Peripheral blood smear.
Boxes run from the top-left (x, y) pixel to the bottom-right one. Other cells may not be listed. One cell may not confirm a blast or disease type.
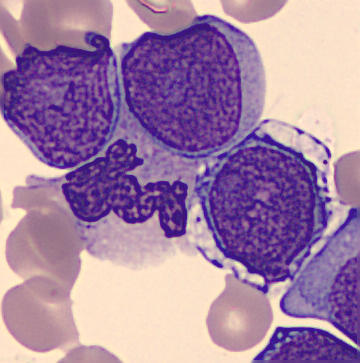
3 cells are marked: myeloblast (2) and undifferentiated blast (1).
Undifferentiated blast: (1, 32) to (114, 171)
Myeloblast: (193, 113) to (356, 310)
Myeloblast: (238, 323) to (360, 362)